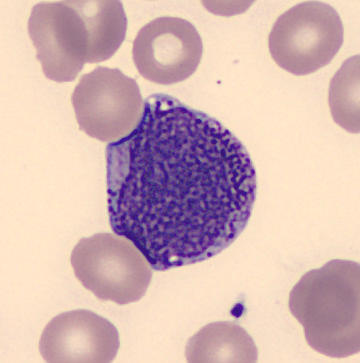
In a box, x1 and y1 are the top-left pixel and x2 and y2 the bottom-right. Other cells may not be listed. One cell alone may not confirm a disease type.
Peripheral blood smear.
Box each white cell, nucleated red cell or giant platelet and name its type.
Myelocyte: x1=103 y1=93 x2=259 y2=272